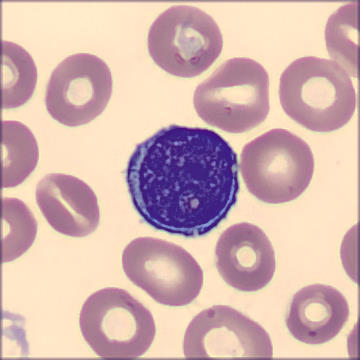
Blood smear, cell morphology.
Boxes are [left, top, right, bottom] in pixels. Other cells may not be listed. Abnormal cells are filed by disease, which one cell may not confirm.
[124, 122, 240, 238]: lymphocyte